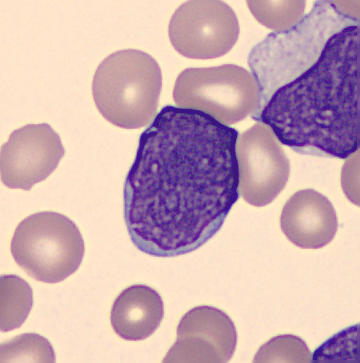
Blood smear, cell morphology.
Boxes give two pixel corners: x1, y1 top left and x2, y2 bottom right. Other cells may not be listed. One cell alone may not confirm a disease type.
x1=121 y1=105 x2=241 y2=258: lymphoblast